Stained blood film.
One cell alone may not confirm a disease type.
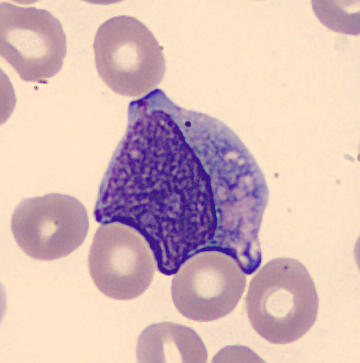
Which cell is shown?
Myeloblast.